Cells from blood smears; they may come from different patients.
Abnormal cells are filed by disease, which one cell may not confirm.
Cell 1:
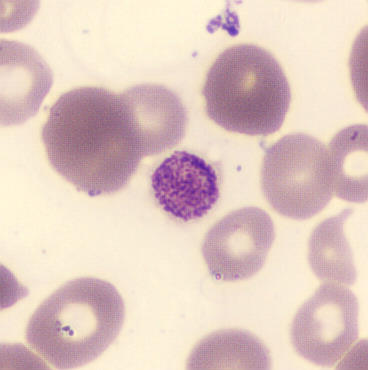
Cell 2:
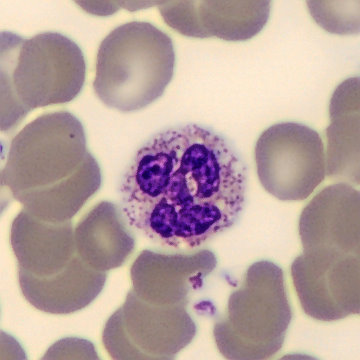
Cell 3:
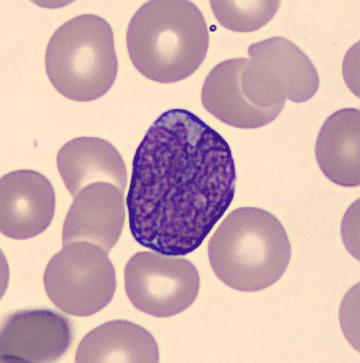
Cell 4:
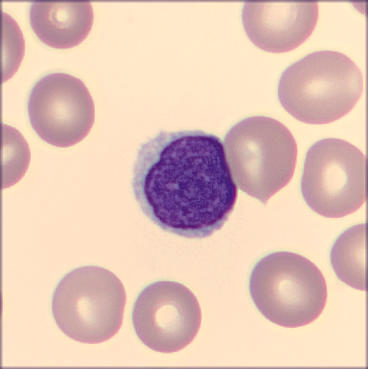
Cell 1: giant platelet
Cell 2: neutrophil
Cell 3: lymphoblast
Cell 4: lymphocyte